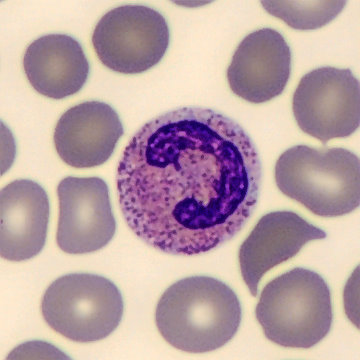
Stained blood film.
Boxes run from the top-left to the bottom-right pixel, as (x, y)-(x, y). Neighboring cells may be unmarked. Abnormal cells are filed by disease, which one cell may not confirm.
(111, 104)-(265, 258): neutrophil